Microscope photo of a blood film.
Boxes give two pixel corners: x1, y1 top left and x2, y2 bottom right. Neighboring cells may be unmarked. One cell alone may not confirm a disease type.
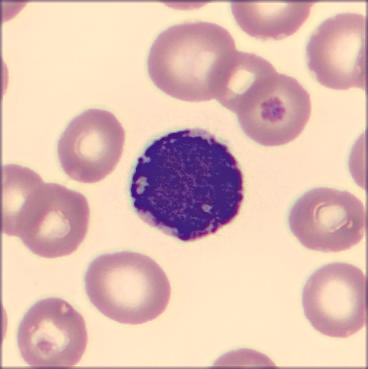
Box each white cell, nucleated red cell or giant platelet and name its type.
Basophil: x1=128 y1=126 x2=244 y2=242